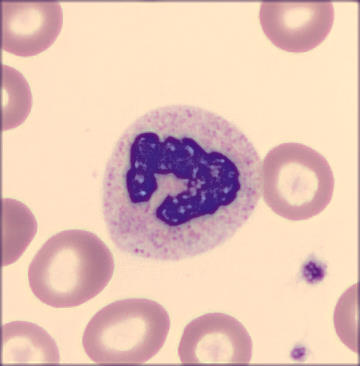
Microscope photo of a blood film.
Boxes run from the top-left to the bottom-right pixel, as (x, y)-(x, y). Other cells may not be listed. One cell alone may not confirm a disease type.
Neutrophil: (102, 102)-(261, 261)